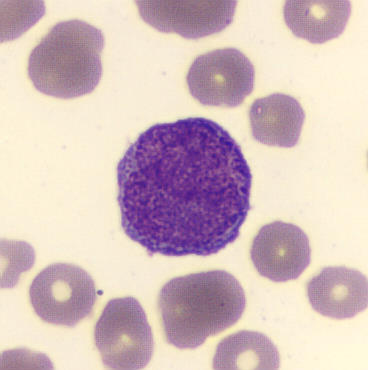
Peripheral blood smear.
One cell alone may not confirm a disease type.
This is an acute promyelocytic leukemia (AML-M3) cell.